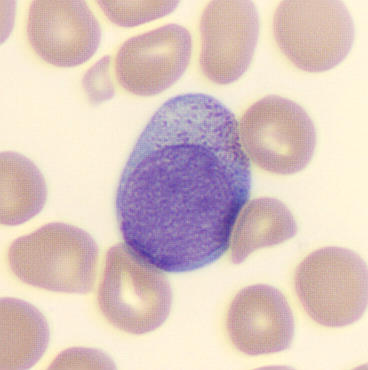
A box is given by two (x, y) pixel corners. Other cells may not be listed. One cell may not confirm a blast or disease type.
Blood smear, cell morphology.
Myeloblast: (112, 88)-(254, 276)